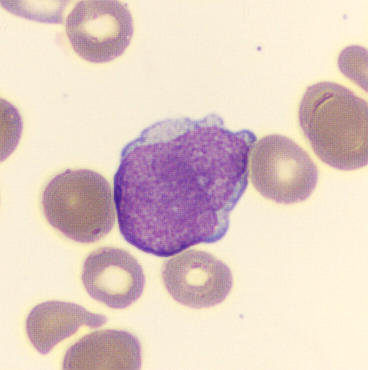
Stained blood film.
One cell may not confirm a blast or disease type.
The cell is an acute promyelocytic leukemia (AML-M3) cell.